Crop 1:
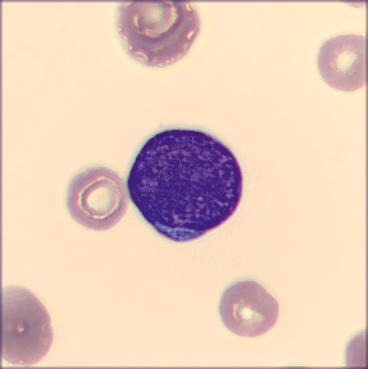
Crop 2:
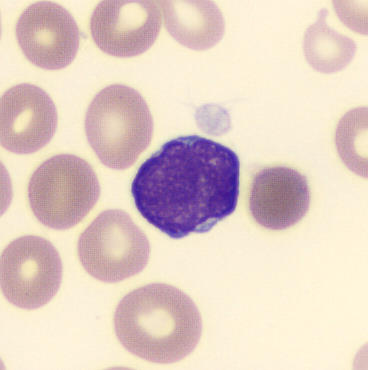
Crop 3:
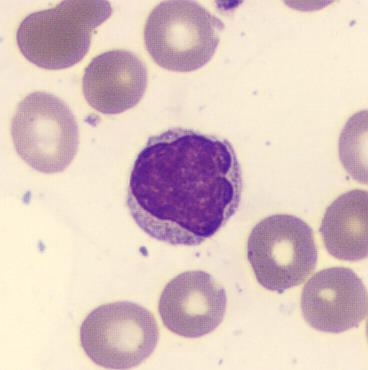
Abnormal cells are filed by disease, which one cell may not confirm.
Stained blood films; one typed cell per picture, not always from one patient.
Crop 1: lymphoblast
Crop 2: mantle cell lymphoma cell
Crop 3: lymphocyte